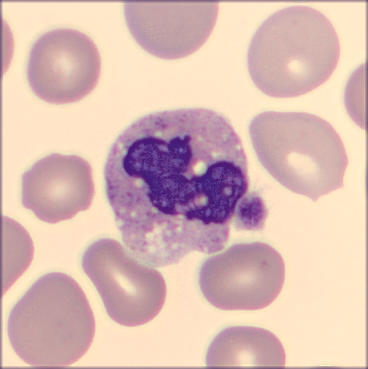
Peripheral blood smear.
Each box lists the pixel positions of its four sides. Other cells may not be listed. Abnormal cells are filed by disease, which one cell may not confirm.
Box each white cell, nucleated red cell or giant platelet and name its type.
Neutrophil: left=102, top=105, right=249, bottom=268